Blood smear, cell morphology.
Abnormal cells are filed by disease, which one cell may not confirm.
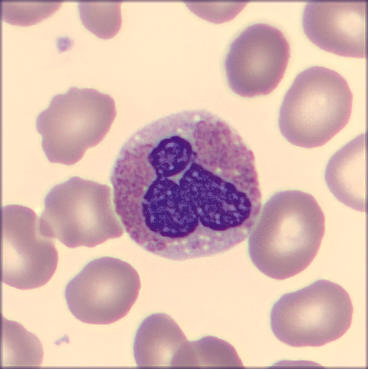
This is an eosinophil.